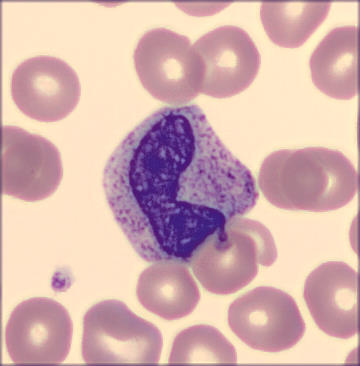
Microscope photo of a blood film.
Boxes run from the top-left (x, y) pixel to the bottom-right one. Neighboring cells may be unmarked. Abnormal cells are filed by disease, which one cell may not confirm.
(100, 104) to (254, 265): neutrophil